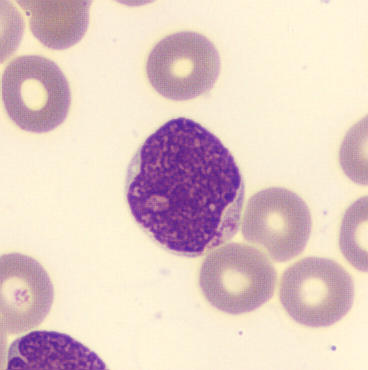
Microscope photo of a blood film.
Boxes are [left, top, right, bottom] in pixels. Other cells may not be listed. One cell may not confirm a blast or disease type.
Myeloblast: [124, 115, 247, 259]